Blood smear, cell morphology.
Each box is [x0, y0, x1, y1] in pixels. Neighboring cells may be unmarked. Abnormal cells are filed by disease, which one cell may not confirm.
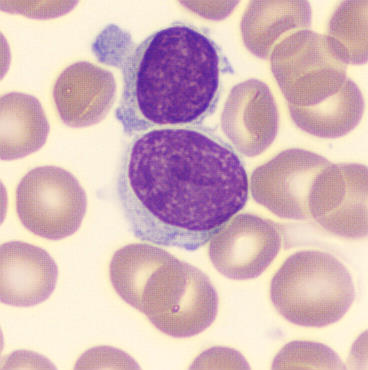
[114, 124, 249, 251]: Sézary cell
[120, 23, 221, 134]: Sézary cell